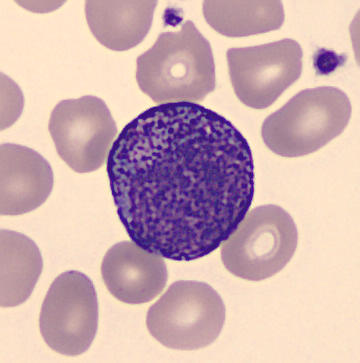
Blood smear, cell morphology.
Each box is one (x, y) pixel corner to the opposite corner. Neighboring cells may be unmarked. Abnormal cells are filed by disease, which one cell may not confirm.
Promyelocyte: (104, 99) to (254, 262)